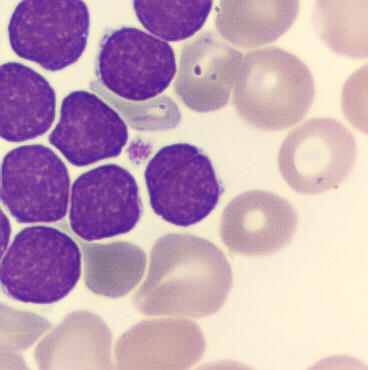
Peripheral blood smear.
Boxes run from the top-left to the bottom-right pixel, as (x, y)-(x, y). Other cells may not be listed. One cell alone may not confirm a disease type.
5 cells are marked: follicular lymphoma cell (5).
Follicular lymphoma cell: (2, 211)-(82, 315)
Follicular lymphoma cell: (36, 73)-(123, 160)
Follicular lymphoma cell: (60, 151)-(137, 231)
Follicular lymphoma cell: (94, 24)-(174, 99)
Follicular lymphoma cell: (148, 131)-(247, 228)